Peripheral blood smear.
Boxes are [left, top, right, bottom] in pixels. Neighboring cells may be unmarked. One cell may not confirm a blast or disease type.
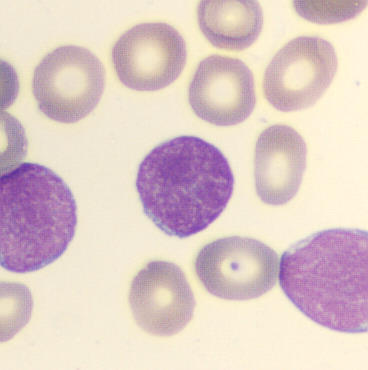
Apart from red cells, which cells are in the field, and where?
3 cells are marked: lymphoblast (3).
Lymphoblast: [0, 164, 78, 263]
Lymphoblast: [133, 133, 237, 241]
Lymphoblast: [264, 219, 368, 323]